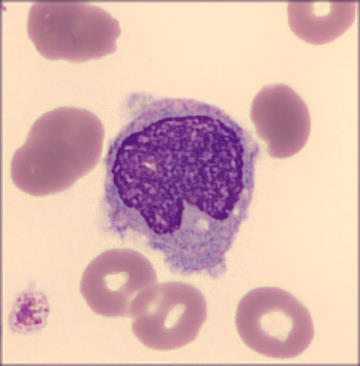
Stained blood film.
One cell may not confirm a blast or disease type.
Cell type: monocyte.